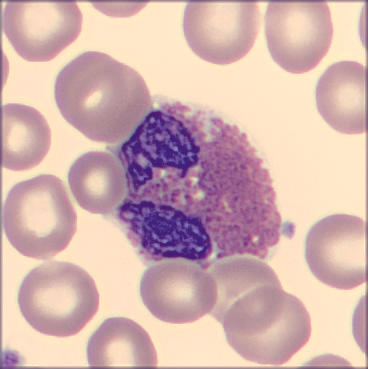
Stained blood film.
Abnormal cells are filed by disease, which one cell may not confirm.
Cell type: eosinophil.